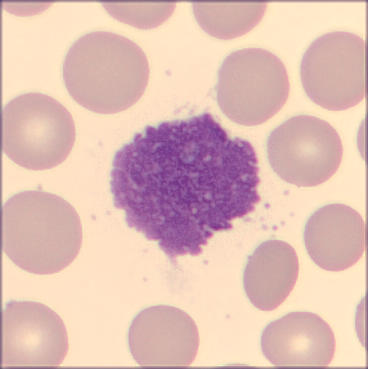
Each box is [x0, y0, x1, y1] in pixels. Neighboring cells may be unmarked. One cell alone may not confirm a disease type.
Microscope photo of a blood film.
Lysed cell: [109, 109, 260, 257]